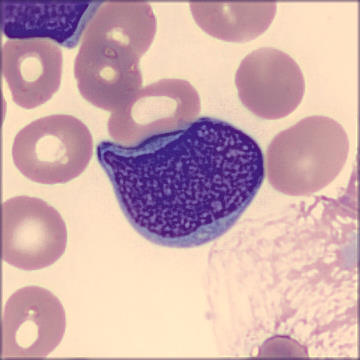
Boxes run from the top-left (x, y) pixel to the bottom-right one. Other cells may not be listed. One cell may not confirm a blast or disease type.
Blood smear, cell morphology.
Undifferentiated blast: (95, 115) to (267, 251)